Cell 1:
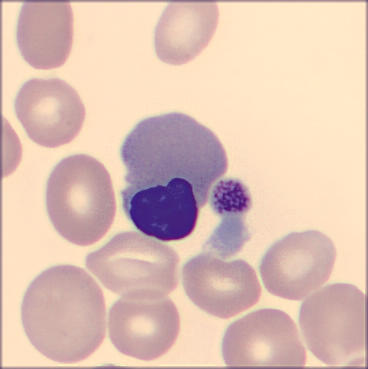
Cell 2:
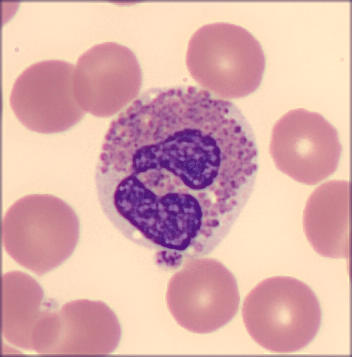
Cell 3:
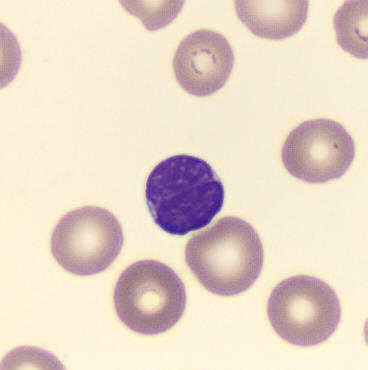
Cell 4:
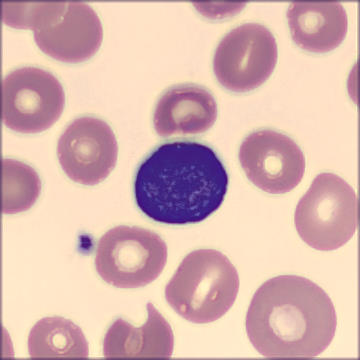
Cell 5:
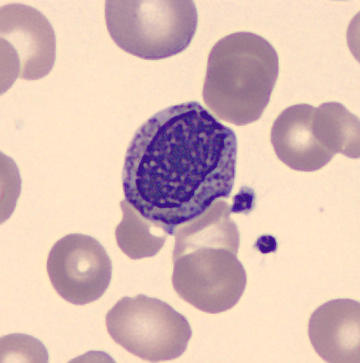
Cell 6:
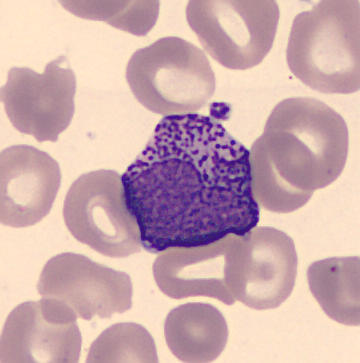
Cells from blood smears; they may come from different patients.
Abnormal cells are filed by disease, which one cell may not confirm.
Cell 1: erythroblast
Cell 2: eosinophil
Cell 3: follicular lymphoma cell
Cell 4: lymphoblast
Cell 5: myelocyte
Cell 6: basophil